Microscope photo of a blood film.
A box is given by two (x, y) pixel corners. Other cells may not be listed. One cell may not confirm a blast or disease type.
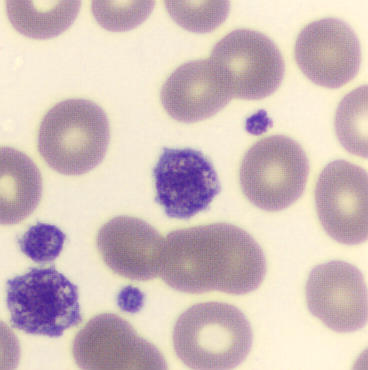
Giant platelet: (3, 265)-(85, 338)
Giant platelet: (150, 142)-(222, 219)